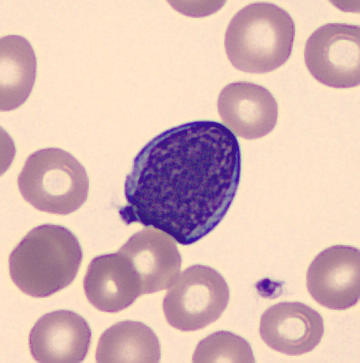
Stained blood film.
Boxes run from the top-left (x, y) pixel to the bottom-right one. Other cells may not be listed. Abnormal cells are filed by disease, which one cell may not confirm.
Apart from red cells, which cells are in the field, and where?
Lymphoblast: (120, 118) to (244, 245)